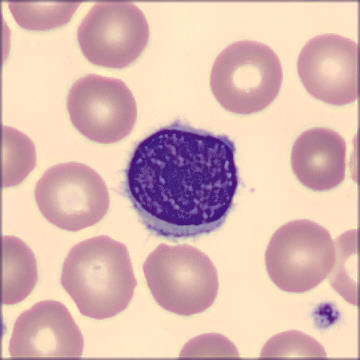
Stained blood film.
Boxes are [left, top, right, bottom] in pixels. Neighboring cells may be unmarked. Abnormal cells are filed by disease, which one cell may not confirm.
Lymphocyte: [124, 119, 241, 239]